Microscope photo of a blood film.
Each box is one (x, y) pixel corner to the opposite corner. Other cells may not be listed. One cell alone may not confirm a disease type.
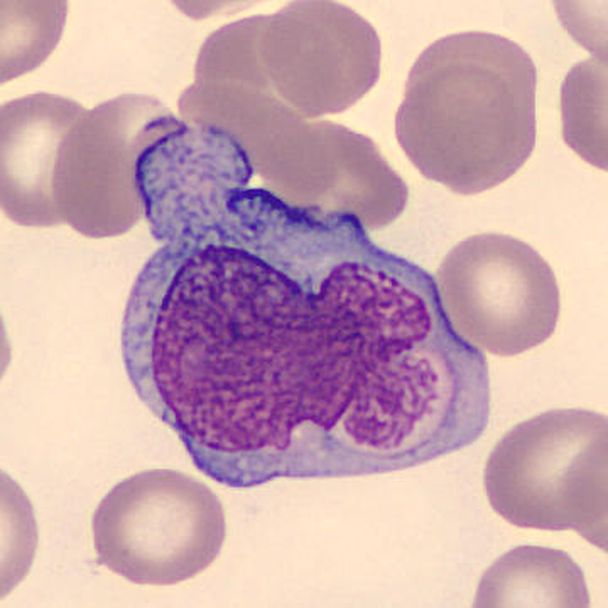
Myeloblast: (102, 116) to (482, 404)